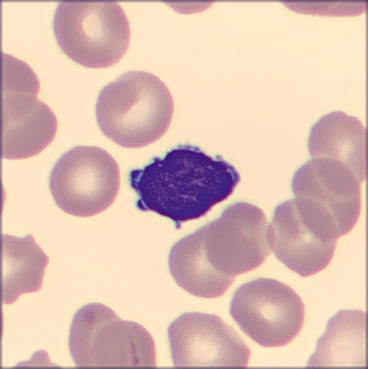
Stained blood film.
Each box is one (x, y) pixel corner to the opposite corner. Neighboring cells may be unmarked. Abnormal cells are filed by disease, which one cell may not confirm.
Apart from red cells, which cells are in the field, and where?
Lymphocyte: (127, 140) to (240, 224)